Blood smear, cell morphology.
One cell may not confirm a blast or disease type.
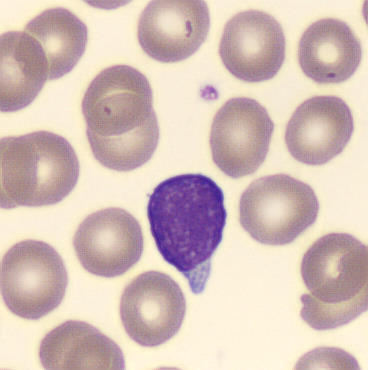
Classified as a lymphoblast.